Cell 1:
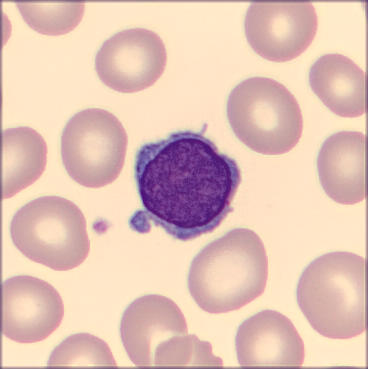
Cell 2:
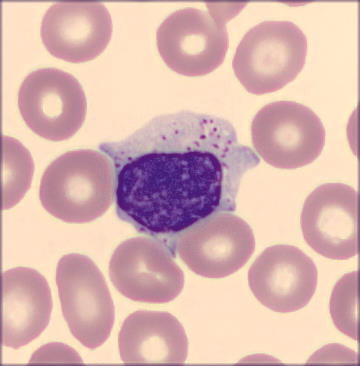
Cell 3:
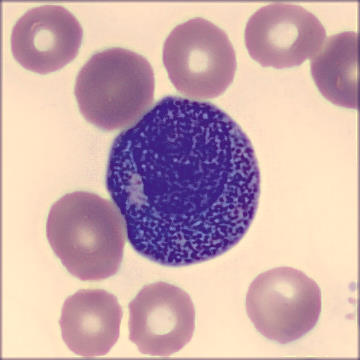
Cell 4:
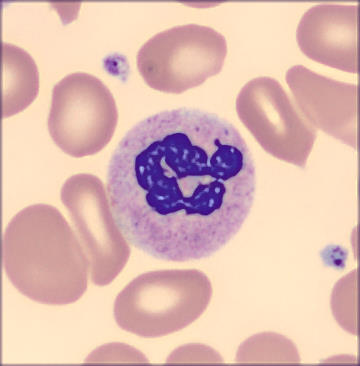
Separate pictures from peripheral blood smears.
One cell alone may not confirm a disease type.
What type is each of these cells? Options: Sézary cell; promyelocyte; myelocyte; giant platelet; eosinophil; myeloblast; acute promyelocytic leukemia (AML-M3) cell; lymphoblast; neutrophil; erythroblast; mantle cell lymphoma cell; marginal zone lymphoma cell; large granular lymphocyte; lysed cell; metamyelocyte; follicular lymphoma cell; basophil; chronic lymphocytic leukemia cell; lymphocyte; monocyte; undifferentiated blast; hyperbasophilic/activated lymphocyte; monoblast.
Cell 1: lymphocyte
Cell 2: large granular lymphocyte
Cell 3: promyelocyte
Cell 4: neutrophil